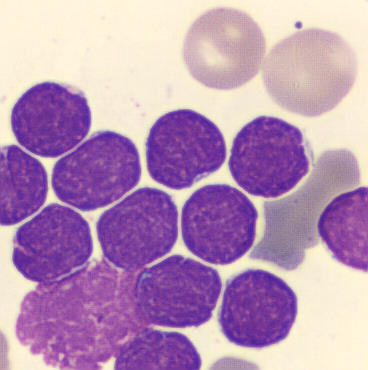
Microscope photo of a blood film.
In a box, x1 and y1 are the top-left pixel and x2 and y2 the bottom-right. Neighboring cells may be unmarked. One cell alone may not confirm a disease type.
5 cells are marked: follicular lymphoma cell (5).
Follicular lymphoma cell: x1=7 y1=79 x2=92 y2=157
Follicular lymphoma cell: x1=129 y1=252 x2=222 y2=329
Follicular lymphoma cell: x1=143 y1=107 x2=225 y2=188
Follicular lymphoma cell: x1=217 y1=249 x2=302 y2=356
Follicular lymphoma cell: x1=219 y1=114 x2=313 y2=191